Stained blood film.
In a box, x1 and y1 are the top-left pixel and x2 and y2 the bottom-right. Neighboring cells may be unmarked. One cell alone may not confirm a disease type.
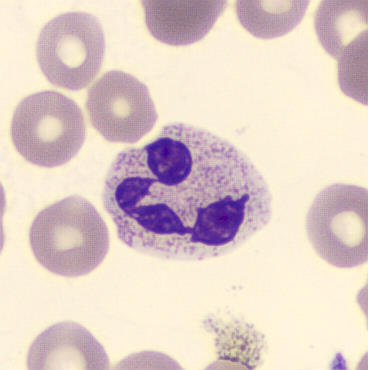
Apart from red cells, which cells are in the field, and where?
Neutrophil: x1=100 y1=121 x2=270 y2=263